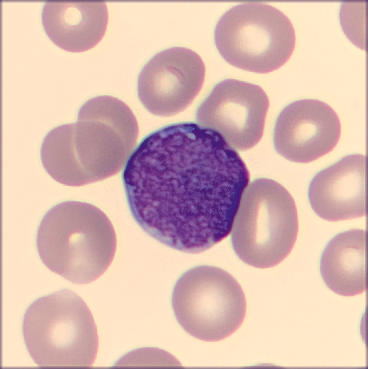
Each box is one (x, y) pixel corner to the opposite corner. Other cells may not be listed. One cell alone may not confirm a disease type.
Microscope photo of a blood film.
Lymphoblast: (121, 120) to (250, 255)